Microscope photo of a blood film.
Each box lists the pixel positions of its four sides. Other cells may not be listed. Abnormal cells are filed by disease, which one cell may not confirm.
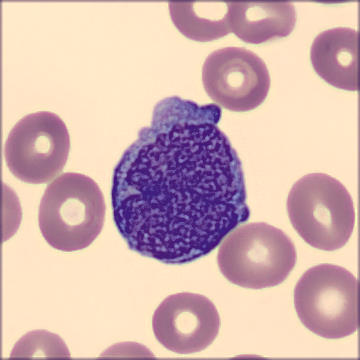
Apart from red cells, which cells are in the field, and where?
Acute promyelocytic leukemia (AML-M3) cell: left=109, top=98, right=251, bottom=265